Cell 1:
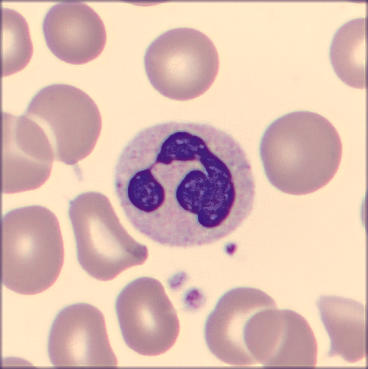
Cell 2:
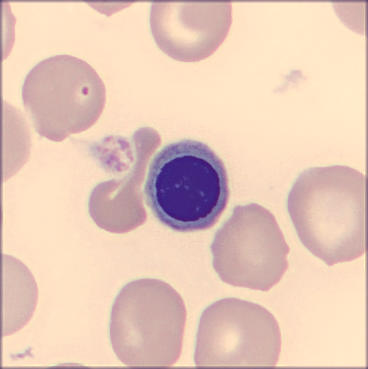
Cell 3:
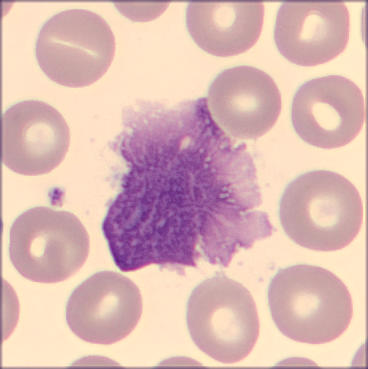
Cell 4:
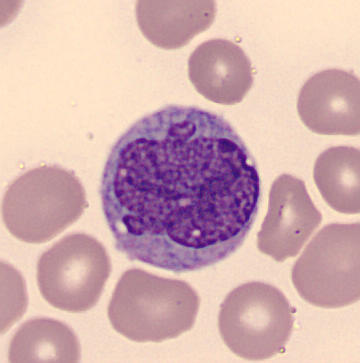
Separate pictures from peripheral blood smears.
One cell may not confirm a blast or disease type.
Cell 1: neutrophil
Cell 2: erythroblast
Cell 3: lysed cell
Cell 4: monoblast